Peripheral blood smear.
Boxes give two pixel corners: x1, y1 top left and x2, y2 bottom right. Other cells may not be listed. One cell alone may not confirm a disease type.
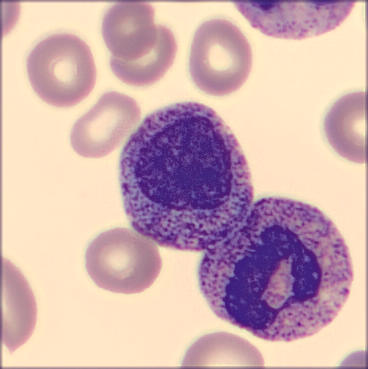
Myelocyte: x1=114 y1=100 x2=253 y2=253
Neutrophil: x1=204 y1=196 x2=347 y2=329